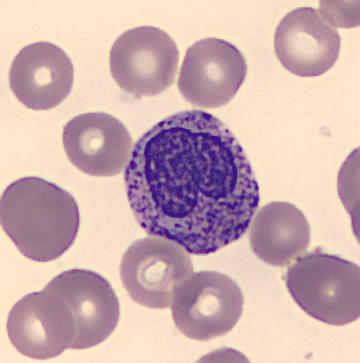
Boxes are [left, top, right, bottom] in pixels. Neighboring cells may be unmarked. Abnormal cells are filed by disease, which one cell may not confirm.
Peripheral blood smear.
Metamyelocyte: [122, 106, 260, 255]